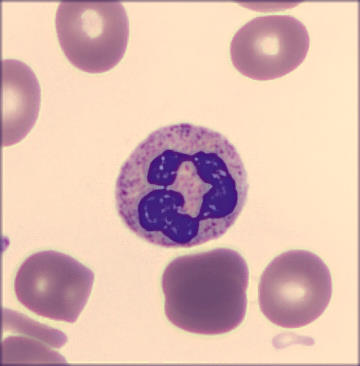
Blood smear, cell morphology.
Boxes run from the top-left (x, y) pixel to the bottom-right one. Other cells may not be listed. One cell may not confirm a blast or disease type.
(114, 120) to (250, 251): neutrophil